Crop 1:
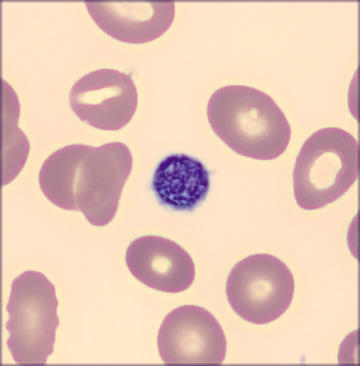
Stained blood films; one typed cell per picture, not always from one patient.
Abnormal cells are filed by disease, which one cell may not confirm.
Giant platelet.
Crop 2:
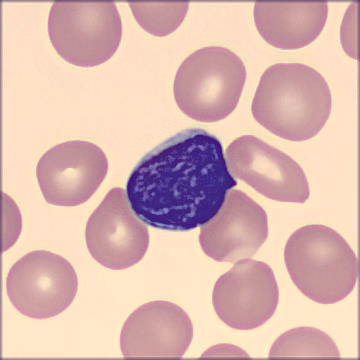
Chronic lymphocytic leukemia cell.